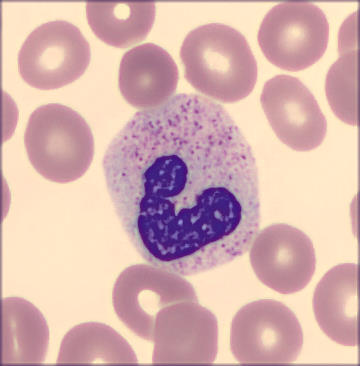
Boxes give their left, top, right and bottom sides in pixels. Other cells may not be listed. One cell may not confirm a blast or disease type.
Peripheral blood smear.
Neutrophil: left=100, top=93, right=260, bottom=277